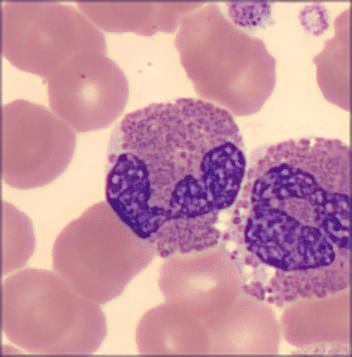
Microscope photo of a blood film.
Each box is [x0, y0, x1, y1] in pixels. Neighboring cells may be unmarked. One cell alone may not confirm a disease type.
Eosinophil: [103, 96, 247, 256]
Eosinophil: [228, 133, 351, 307]